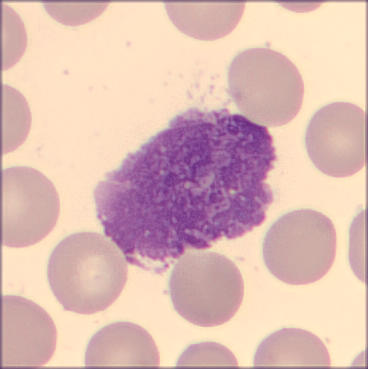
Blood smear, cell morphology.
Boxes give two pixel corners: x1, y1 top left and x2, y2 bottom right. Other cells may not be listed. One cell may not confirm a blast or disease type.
Lysed cell: x1=94 y1=105 x2=273 y2=275